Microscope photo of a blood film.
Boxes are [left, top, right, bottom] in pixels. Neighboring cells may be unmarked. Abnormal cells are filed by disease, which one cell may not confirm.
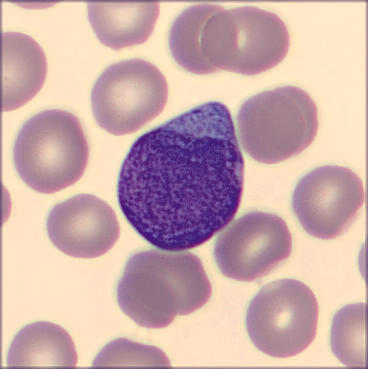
[114, 100, 245, 251]: myeloblast